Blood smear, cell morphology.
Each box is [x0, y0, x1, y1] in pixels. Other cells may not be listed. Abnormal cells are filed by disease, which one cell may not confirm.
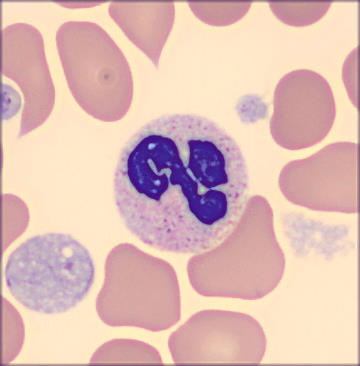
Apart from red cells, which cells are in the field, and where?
Neutrophil: [110, 112, 249, 257]